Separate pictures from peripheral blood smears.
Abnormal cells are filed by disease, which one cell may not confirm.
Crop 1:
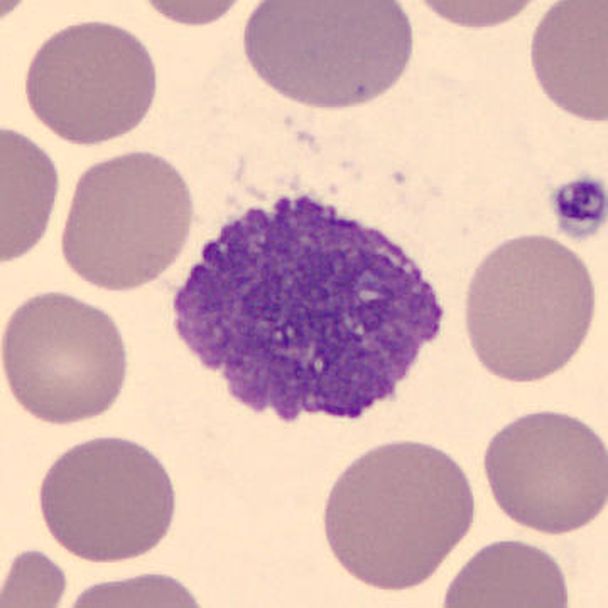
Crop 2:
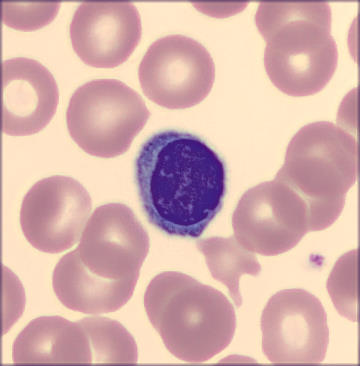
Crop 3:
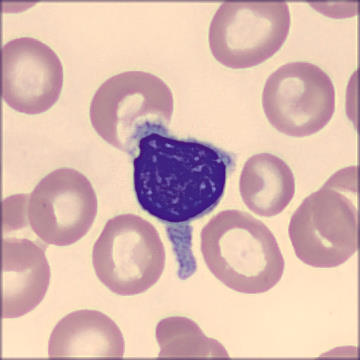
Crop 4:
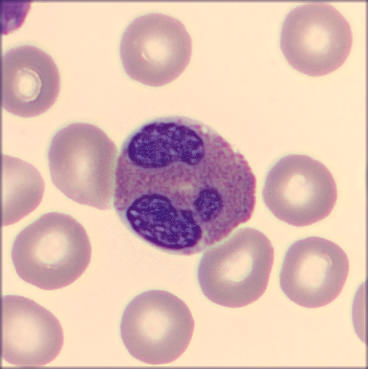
Crop 1: lysed cell
Crop 2: lymphocyte
Crop 3: large granular lymphocyte
Crop 4: eosinophil